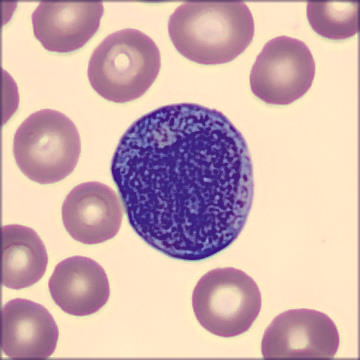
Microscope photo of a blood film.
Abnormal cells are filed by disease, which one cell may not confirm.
Acute promyelocytic leukemia (AML-M3) cell.